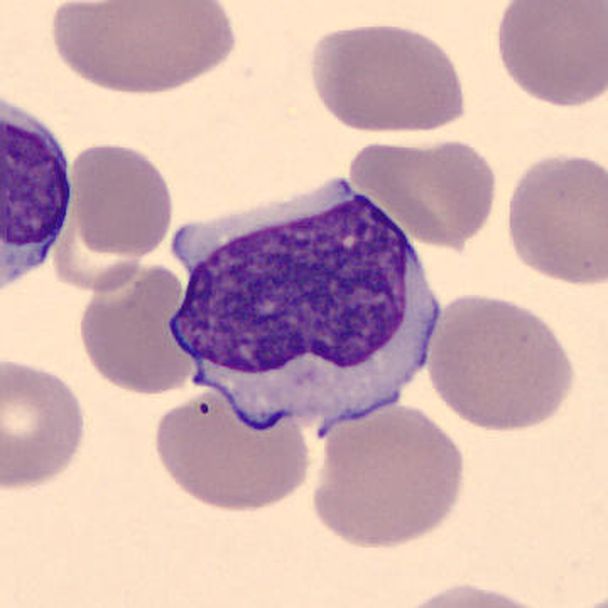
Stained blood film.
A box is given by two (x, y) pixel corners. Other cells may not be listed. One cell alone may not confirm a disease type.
Marginal zone lymphoma cell: (166, 178)-(441, 434)